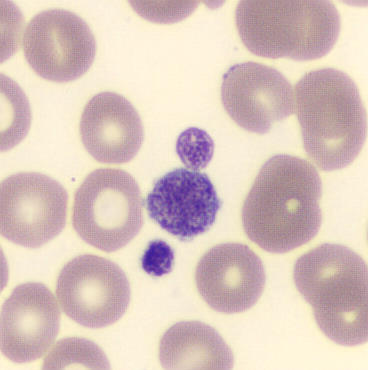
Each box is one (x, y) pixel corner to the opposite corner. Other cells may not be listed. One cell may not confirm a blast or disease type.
Microscope photo of a blood film.
Giant platelet: (144, 166) to (222, 240)